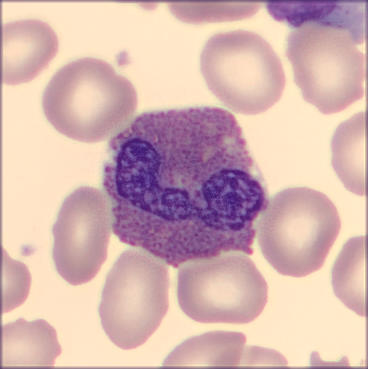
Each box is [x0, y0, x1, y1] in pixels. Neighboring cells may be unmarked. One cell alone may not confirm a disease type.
Stained blood film.
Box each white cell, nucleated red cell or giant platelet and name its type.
Eosinophil: [100, 104, 268, 266]